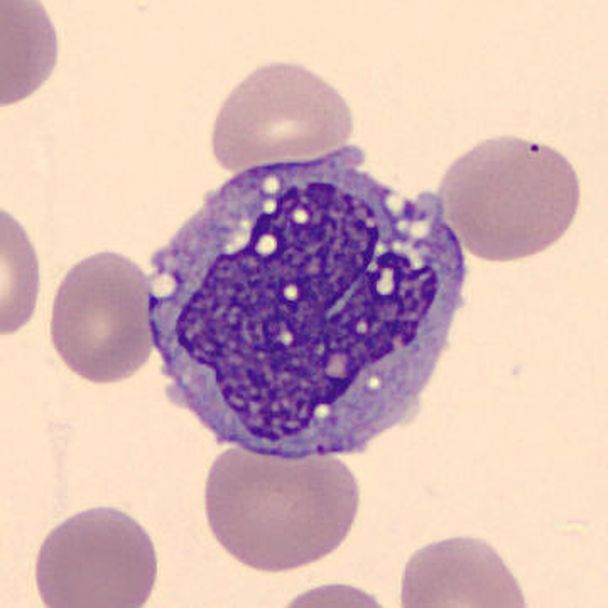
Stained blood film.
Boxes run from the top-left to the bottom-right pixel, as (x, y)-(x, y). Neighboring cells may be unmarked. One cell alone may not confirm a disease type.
Monocyte: (147, 139)-(468, 463)